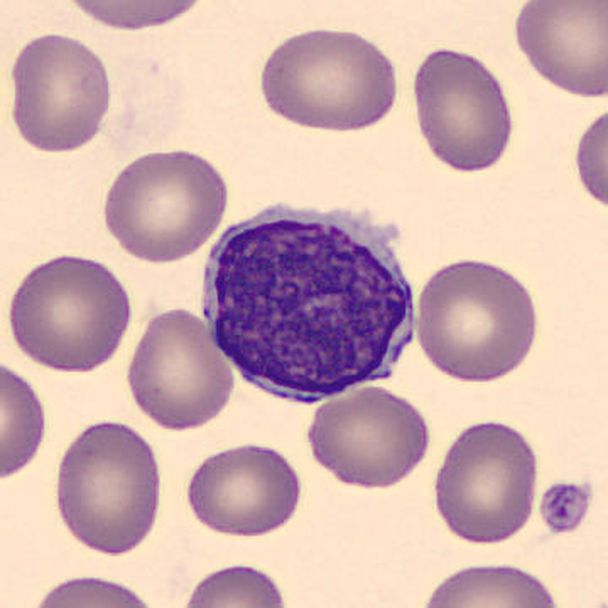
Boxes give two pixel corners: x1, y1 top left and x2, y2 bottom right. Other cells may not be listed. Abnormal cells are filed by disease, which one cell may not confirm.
Blood smear, cell morphology.
x1=203 y1=200 x2=415 y2=406: marginal zone lymphoma cell